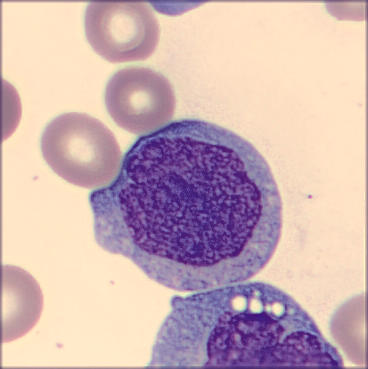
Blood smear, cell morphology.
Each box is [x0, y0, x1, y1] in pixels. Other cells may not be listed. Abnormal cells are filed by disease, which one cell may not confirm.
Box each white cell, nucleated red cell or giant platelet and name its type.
Monoblast: [87, 116, 286, 294]
Monoblast: [132, 300, 368, 369]